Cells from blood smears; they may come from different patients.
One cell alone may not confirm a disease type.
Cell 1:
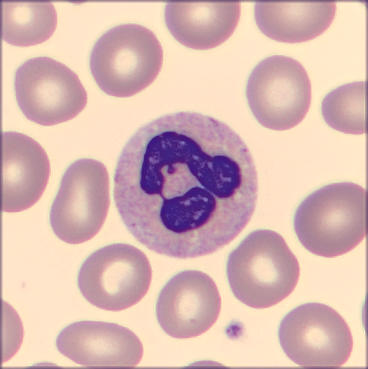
Neutrophil.
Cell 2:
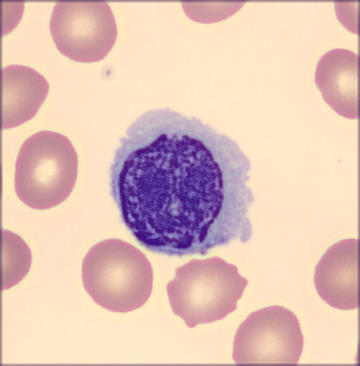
Lymphocyte.